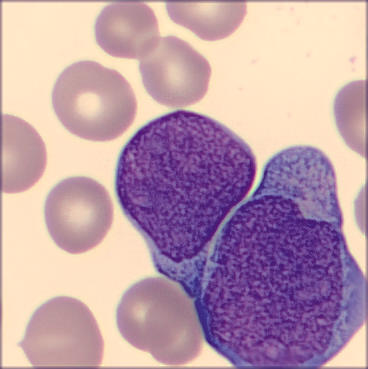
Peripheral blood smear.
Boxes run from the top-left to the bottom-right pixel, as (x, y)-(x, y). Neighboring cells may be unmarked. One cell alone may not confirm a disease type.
Large granular lymphocyte: (100, 99)-(340, 341)
Myeloblast: (182, 132)-(364, 359)